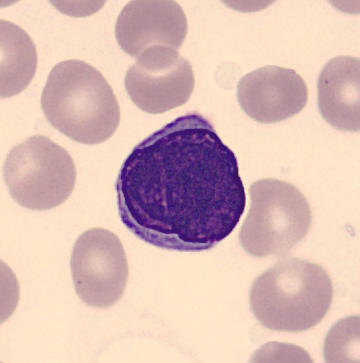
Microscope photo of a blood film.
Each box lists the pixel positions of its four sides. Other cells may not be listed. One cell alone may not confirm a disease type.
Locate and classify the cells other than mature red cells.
Sézary cell: left=113, top=112, right=248, bottom=255